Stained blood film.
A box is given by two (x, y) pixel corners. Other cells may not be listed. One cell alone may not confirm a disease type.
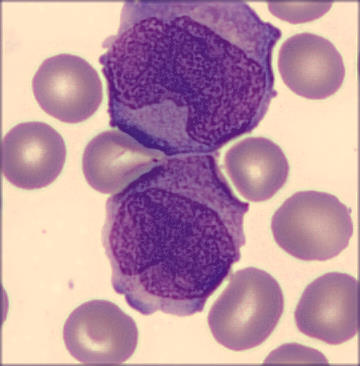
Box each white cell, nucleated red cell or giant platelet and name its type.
Acute promyelocytic leukemia (AML-M3) cell: (98, 2)-(280, 161)
Acute promyelocytic leukemia (AML-M3) cell: (99, 155)-(247, 318)